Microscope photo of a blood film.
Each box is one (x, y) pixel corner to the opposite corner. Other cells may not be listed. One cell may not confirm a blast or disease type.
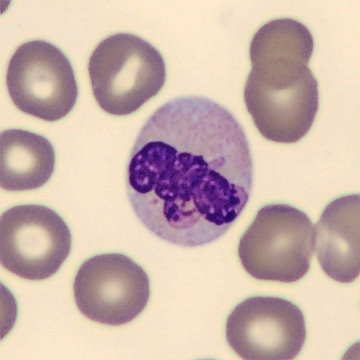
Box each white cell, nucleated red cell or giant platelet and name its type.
Neutrophil: (124, 95) to (255, 251)